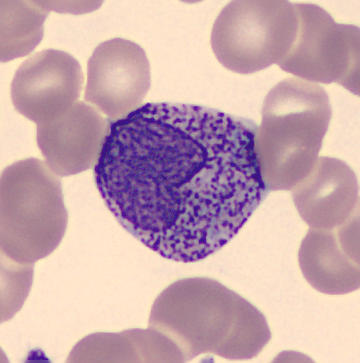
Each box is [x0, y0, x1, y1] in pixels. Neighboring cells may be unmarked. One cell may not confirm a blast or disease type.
Peripheral blood smear.
[93, 96, 265, 265]: promyelocyte